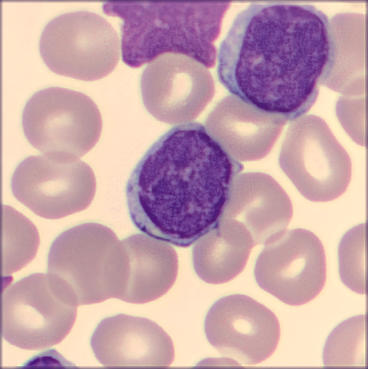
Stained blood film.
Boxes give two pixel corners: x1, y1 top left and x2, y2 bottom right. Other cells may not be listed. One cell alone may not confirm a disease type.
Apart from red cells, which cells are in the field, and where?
Chronic lymphocytic leukemia cell: x1=124 y1=124 x2=236 y2=247
Chronic lymphocytic leukemia cell: x1=224 y1=0 x2=326 y2=118